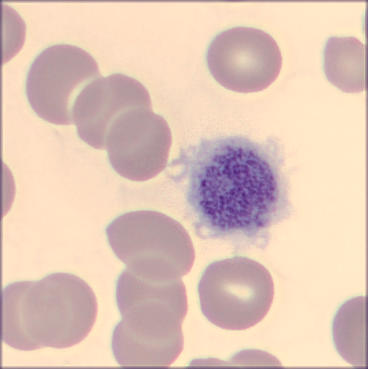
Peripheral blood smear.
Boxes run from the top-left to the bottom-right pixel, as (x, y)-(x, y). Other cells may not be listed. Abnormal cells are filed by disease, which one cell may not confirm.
Giant platelet: (184, 133)-(289, 250)